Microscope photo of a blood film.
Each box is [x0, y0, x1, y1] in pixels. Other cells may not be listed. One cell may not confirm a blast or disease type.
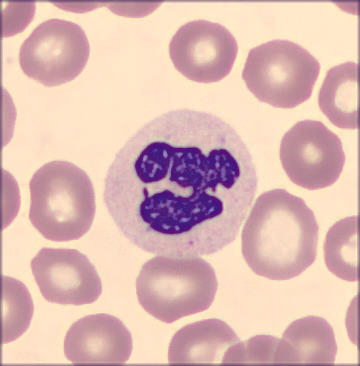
Neutrophil: [103, 106, 257, 257]